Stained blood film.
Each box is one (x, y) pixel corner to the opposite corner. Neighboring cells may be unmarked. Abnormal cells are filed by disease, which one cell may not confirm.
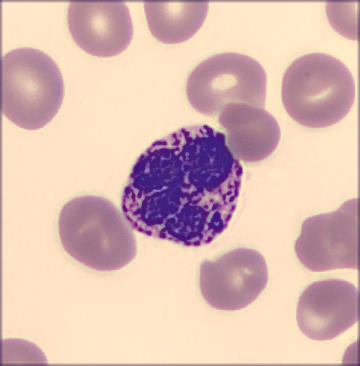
Basophil: (119, 122) to (244, 248)